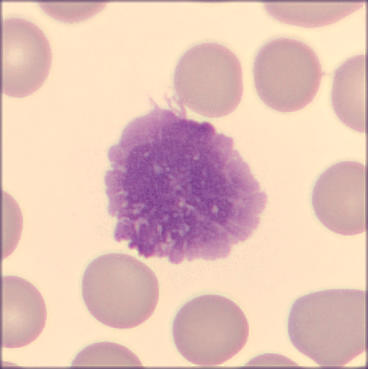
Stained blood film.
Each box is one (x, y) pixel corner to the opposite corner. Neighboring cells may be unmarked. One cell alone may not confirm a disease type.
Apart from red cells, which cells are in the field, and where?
Lysed cell: (102, 109) to (264, 264)